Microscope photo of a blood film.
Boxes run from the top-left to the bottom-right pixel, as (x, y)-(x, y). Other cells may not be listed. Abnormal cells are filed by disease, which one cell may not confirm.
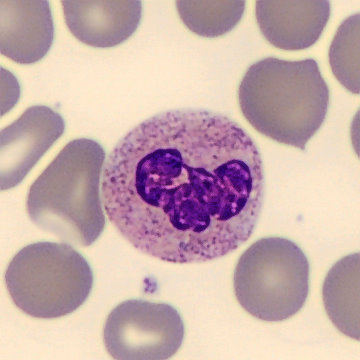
(97, 104)-(269, 265): neutrophil